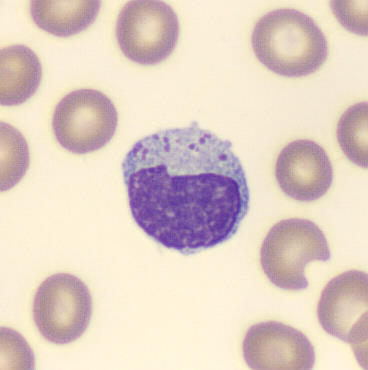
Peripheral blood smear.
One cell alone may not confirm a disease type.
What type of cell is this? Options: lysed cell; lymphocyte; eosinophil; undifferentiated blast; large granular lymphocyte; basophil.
The cell is a large granular lymphocyte.